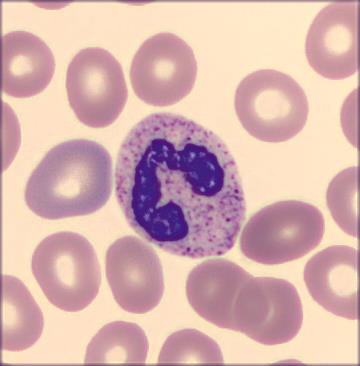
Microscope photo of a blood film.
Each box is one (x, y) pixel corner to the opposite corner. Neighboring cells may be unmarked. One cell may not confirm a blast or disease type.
Neutrophil: (112, 111) to (246, 260)